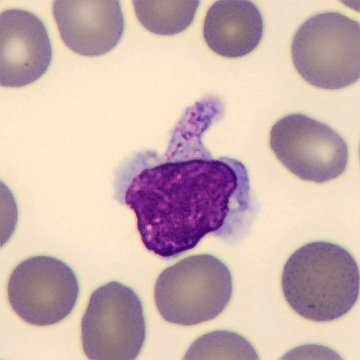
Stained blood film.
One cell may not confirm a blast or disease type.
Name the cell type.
This is a lymphocyte.